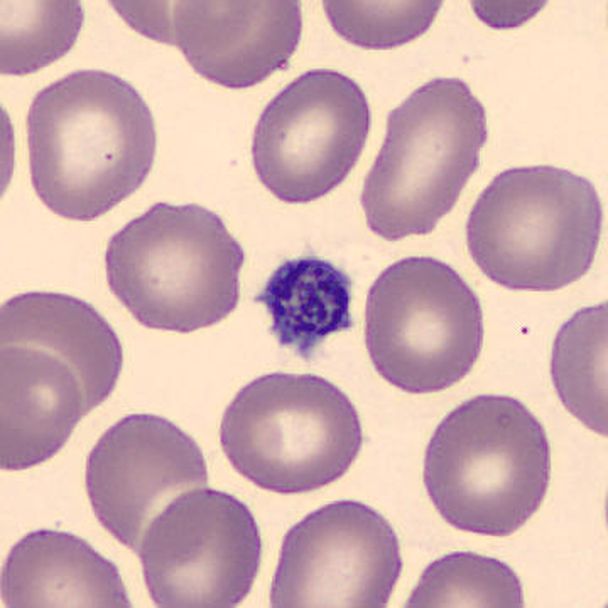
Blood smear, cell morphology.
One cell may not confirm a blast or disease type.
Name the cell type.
Giant platelet.